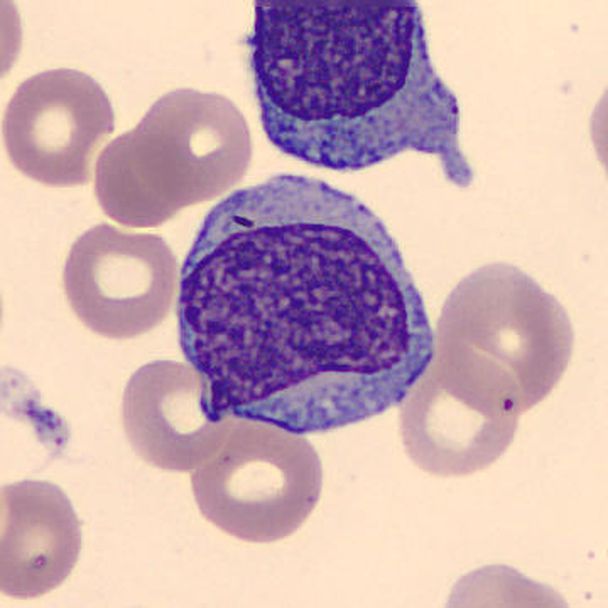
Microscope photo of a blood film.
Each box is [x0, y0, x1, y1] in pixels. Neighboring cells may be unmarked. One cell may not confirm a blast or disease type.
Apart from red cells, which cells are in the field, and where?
Monoblast: [172, 175, 431, 436]
Myeloblast: [220, 0, 484, 180]